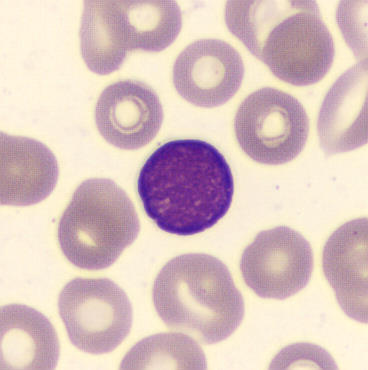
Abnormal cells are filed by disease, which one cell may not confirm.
Microscope photo of a blood film.
Mantle cell lymphoma cell.